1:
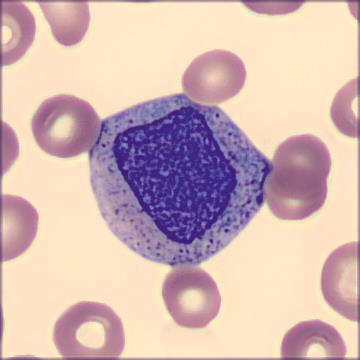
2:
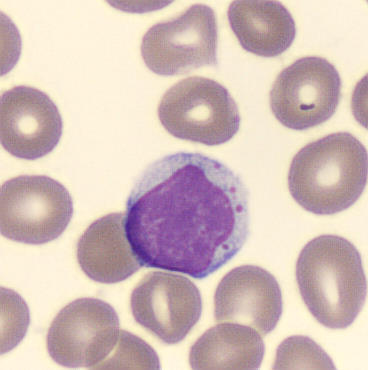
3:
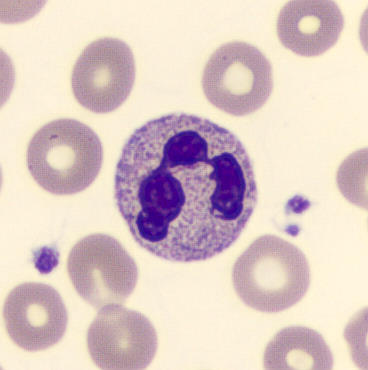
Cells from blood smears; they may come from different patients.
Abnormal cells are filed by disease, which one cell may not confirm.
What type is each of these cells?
1: acute promyelocytic leukemia (AML-M3) cell
2: large granular lymphocyte
3: neutrophil